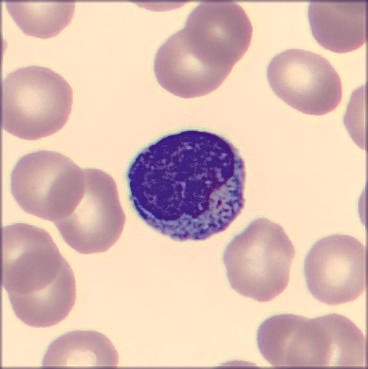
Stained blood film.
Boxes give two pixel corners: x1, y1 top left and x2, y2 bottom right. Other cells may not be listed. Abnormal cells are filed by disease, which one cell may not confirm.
x1=124 y1=126 x2=247 y2=243: large granular lymphocyte